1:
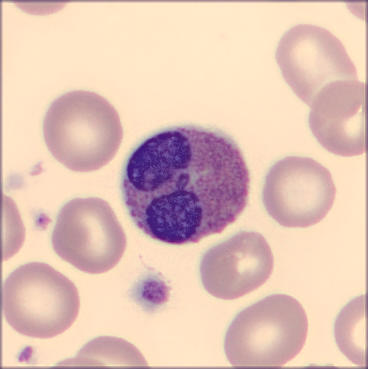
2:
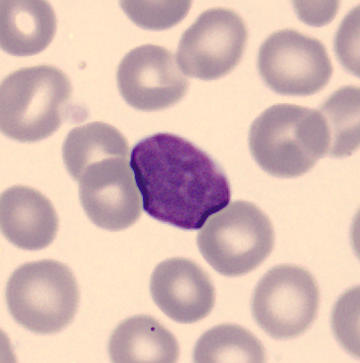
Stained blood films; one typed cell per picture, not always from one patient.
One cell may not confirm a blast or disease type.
1: eosinophil
2: follicular lymphoma cell